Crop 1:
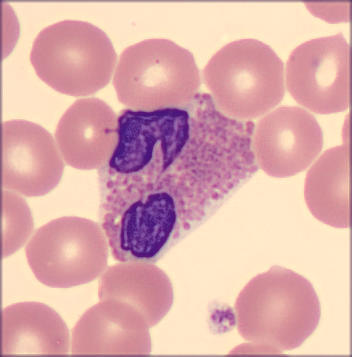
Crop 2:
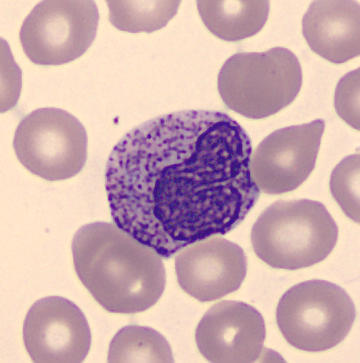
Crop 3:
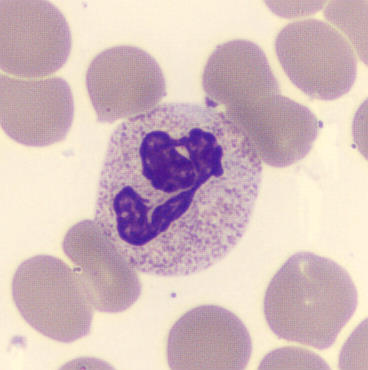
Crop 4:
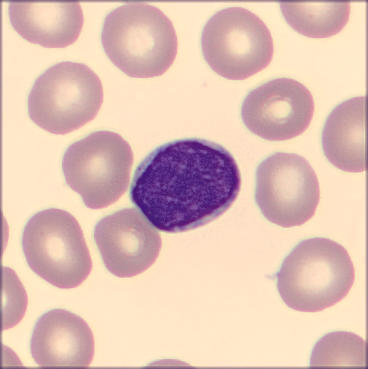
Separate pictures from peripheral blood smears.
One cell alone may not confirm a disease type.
Crop 1: eosinophil
Crop 2: metamyelocyte
Crop 3: neutrophil
Crop 4: chronic lymphocytic leukemia cell